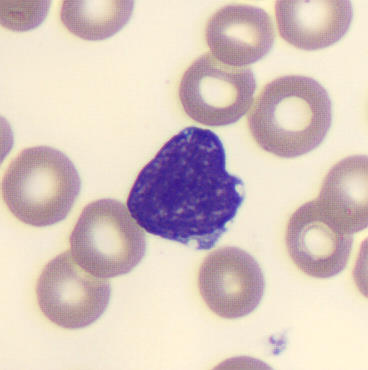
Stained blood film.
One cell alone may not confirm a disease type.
Lymphoblast.